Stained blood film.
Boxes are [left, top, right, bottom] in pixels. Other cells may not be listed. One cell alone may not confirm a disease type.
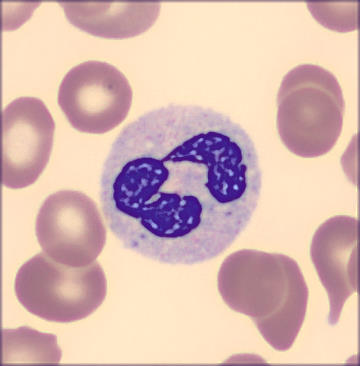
Neutrophil: [98, 102, 263, 267]